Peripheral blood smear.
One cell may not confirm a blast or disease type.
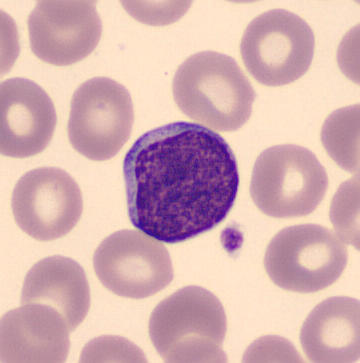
The cell is a chronic lymphocytic leukemia cell.